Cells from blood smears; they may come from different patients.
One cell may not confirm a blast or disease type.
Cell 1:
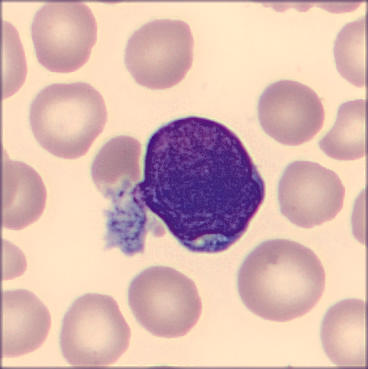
Sézary cell.
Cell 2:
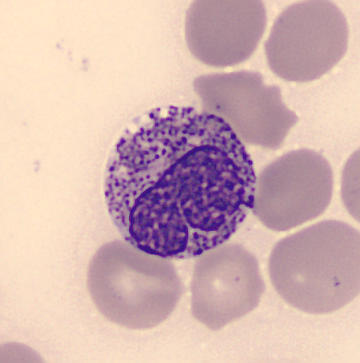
Metamyelocyte.